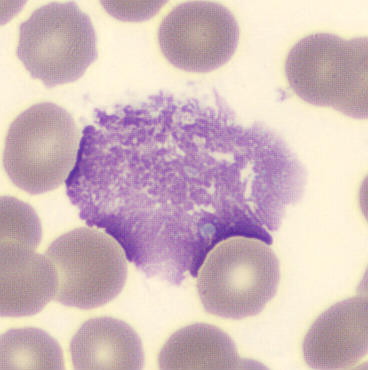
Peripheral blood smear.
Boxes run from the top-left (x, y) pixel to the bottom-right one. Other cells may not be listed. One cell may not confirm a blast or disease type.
(67, 85) to (305, 288): lysed cell